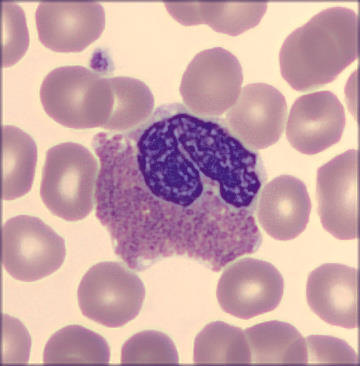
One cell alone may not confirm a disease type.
Blood smear, cell morphology.
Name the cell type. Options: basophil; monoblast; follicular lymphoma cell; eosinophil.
Eosinophil.